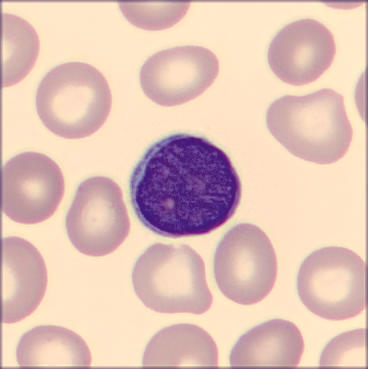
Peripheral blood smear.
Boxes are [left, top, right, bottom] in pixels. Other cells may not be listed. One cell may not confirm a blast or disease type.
Sézary cell: [127, 131, 241, 239]